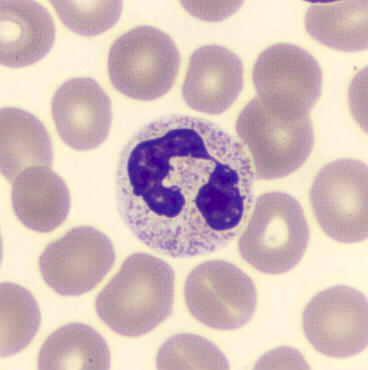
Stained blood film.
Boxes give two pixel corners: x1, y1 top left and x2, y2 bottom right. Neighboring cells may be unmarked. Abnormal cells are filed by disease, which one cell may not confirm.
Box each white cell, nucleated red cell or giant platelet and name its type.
Neutrophil: x1=112 y1=114 x2=255 y2=261